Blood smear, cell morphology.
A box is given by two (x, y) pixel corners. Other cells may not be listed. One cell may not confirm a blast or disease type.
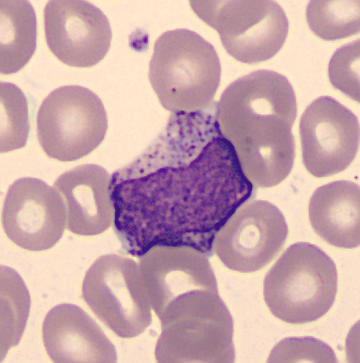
(106, 110)-(252, 263): myelocyte